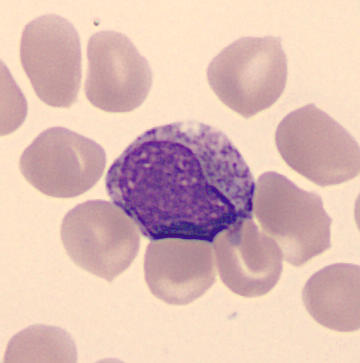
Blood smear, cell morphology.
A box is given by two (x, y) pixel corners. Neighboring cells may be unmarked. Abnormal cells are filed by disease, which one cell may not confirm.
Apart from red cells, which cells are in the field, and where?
Myelocyte: (104, 117)-(253, 243)